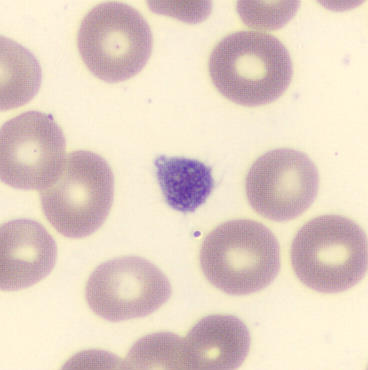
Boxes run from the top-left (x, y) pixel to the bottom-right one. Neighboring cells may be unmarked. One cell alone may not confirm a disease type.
Blood smear, cell morphology.
Giant platelet: (144, 135) to (229, 219)